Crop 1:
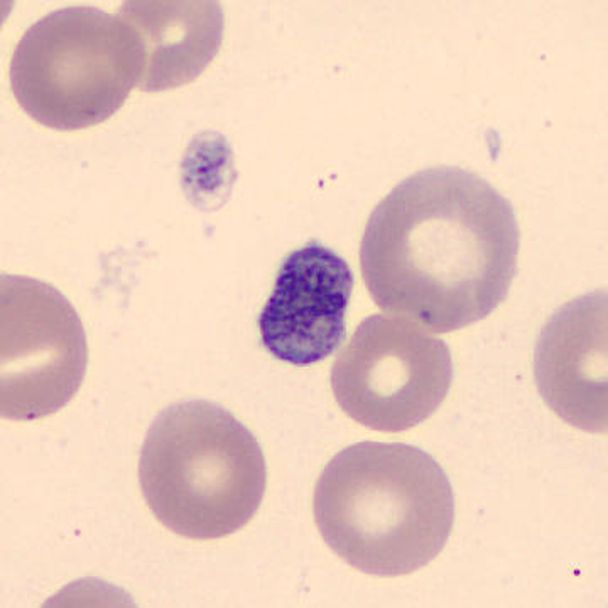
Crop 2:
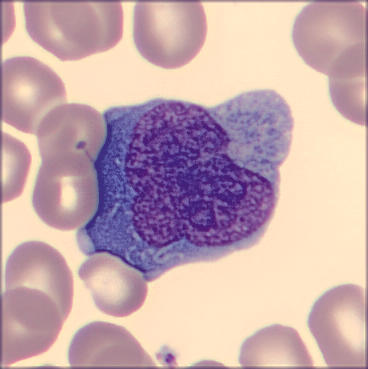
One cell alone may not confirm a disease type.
Stained blood films; one typed cell per picture, not always from one patient.
Crop 1: giant platelet
Crop 2: hyperbasophilic/activated lymphocyte